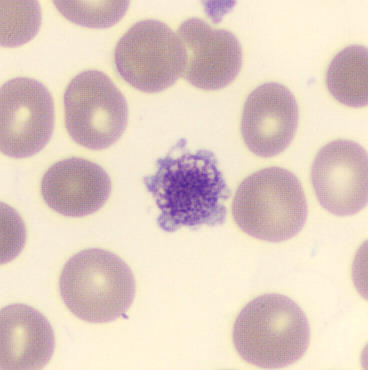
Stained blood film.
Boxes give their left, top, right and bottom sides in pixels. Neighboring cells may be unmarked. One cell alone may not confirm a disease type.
left=144, top=140, right=230, bottom=233: giant platelet